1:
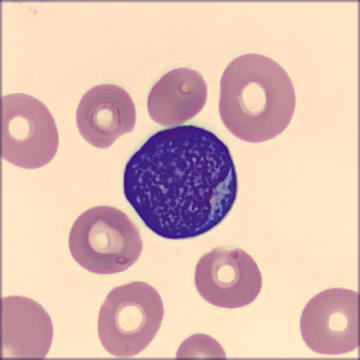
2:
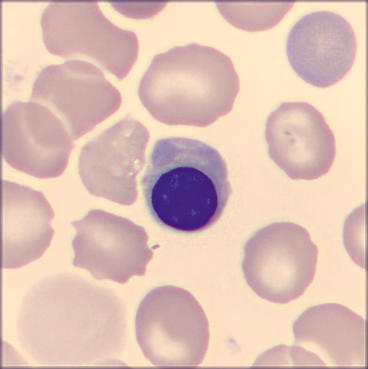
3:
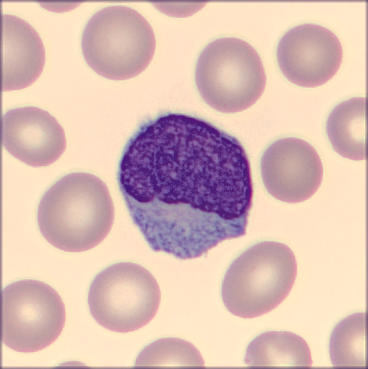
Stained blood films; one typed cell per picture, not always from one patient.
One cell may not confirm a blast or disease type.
1: lymphoblast
2: erythroblast
3: chronic lymphocytic leukemia cell